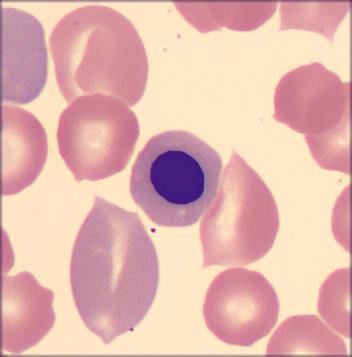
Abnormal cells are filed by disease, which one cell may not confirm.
Peripheral blood smear.
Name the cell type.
The cell is an erythroblast.